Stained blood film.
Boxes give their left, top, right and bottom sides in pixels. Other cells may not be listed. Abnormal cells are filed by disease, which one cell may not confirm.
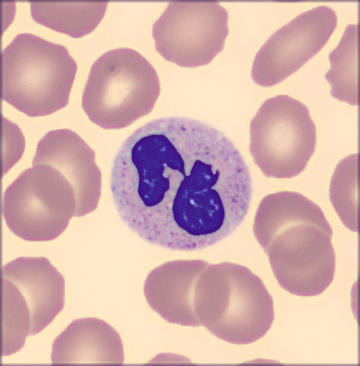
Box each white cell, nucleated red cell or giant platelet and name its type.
Neutrophil: left=108, top=115, right=252, bottom=254